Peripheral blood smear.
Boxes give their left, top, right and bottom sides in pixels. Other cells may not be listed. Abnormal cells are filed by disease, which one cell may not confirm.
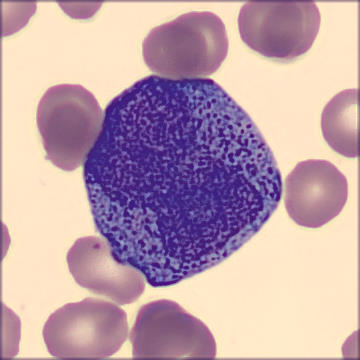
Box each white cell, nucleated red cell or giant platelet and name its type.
Acute promyelocytic leukemia (AML-M3) cell: left=82, top=73, right=280, bottom=287